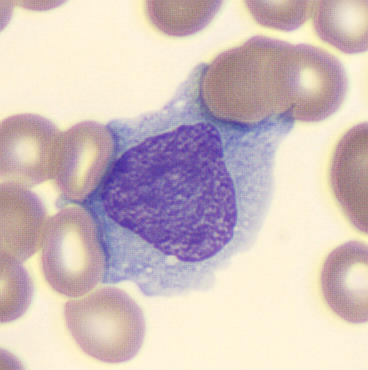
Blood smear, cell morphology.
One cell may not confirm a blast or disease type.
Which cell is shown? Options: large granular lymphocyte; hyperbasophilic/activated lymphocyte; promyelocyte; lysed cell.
This is a hyperbasophilic/activated lymphocyte.